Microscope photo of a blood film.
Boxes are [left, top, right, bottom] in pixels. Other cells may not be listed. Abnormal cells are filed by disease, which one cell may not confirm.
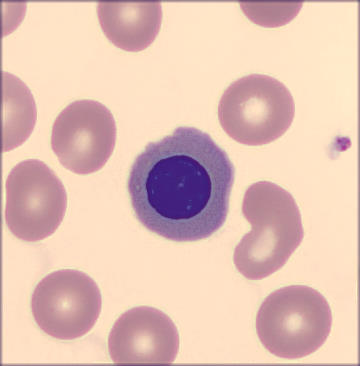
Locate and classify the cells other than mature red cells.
Erythroblast: [127, 124, 234, 242]